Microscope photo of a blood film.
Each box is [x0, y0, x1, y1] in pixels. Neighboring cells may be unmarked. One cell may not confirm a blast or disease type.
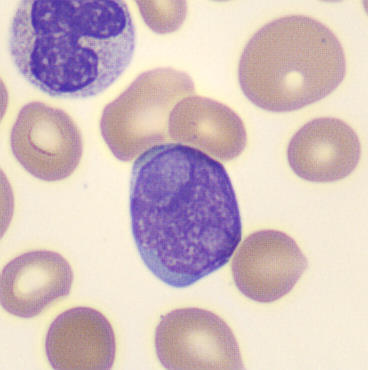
Neutrophil: [8, 0, 138, 102]
Undifferentiated blast: [125, 140, 244, 288]